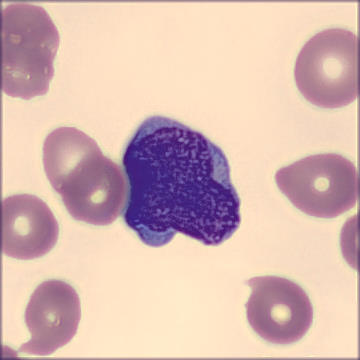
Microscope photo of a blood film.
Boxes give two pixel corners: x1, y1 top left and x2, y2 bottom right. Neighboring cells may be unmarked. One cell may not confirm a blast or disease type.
x1=118 y1=115 x2=242 y2=248: undifferentiated blast